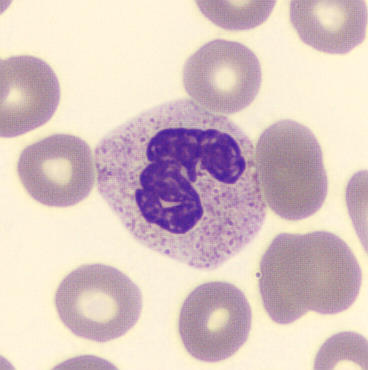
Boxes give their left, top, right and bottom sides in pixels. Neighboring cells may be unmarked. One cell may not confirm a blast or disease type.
Blood smear, cell morphology.
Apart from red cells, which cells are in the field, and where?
Neutrophil: left=95, top=96, right=267, bottom=273